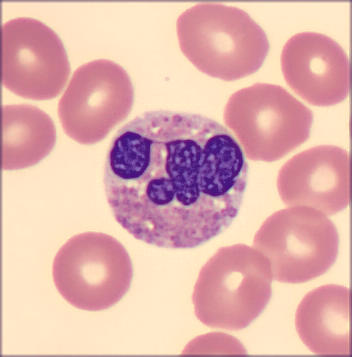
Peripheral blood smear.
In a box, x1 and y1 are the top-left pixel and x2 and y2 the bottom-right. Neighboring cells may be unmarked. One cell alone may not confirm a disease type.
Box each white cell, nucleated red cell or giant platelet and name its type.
Eosinophil: x1=100 y1=107 x2=247 y2=252